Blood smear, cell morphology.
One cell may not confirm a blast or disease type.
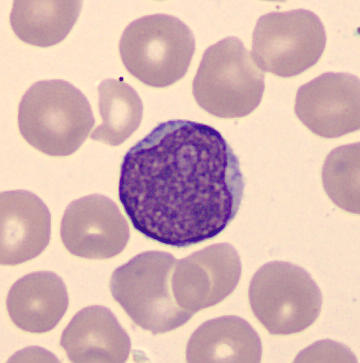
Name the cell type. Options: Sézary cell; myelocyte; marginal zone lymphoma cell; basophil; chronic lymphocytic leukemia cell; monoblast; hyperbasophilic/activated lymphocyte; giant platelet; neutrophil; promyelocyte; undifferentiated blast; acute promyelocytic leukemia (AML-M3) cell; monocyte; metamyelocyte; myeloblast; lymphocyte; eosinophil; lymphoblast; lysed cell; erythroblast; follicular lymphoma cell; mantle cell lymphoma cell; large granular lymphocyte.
The cell is a mantle cell lymphoma cell.